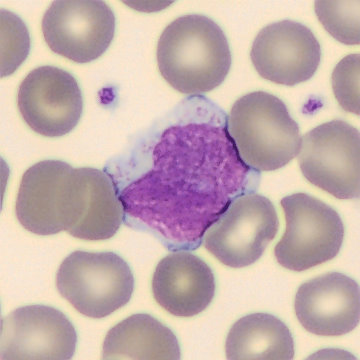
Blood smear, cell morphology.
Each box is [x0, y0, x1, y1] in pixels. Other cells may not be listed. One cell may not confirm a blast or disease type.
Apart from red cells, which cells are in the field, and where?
Large granular lymphocyte: [100, 94, 258, 253]